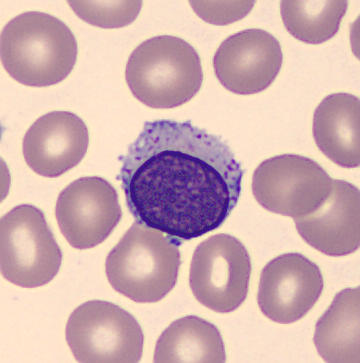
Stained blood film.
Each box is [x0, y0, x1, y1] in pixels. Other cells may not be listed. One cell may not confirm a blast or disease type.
Large granular lymphocyte: [118, 116, 243, 241]